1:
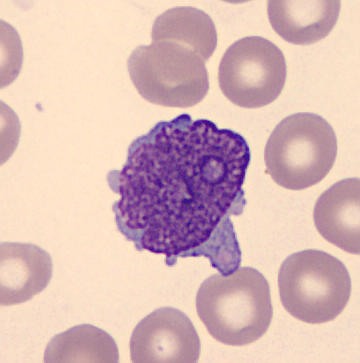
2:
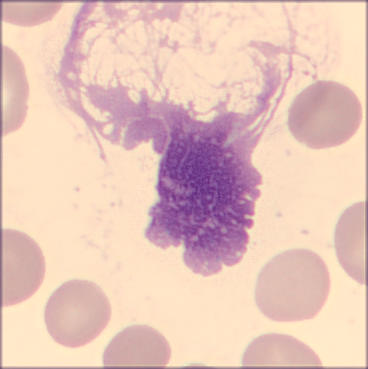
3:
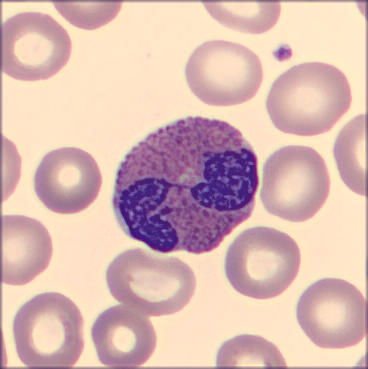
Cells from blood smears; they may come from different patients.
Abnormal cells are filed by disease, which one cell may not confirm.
1: lymphoblast
2: lysed cell
3: eosinophil